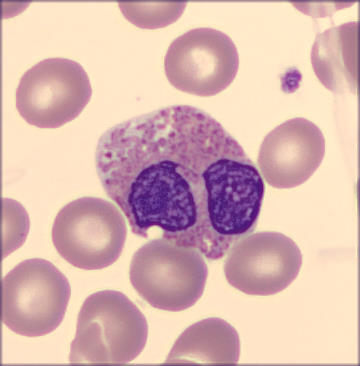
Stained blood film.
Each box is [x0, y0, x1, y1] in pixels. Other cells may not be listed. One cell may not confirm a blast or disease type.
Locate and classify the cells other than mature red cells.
Eosinophil: [94, 101, 261, 261]